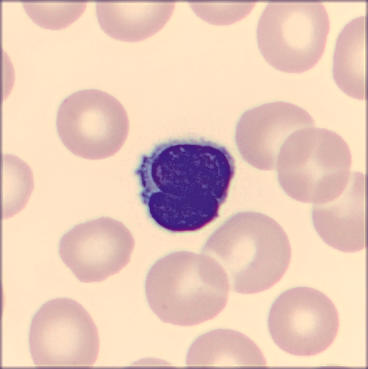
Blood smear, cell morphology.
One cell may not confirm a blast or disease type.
This is a Sézary cell.